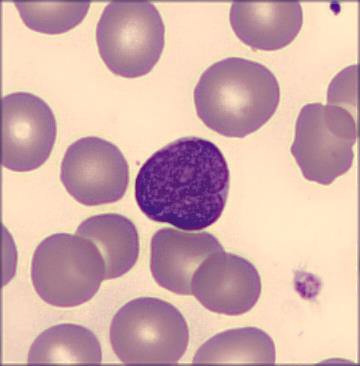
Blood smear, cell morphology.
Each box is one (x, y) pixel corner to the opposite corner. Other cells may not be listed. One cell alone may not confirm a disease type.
(133, 134) to (231, 231): follicular lymphoma cell